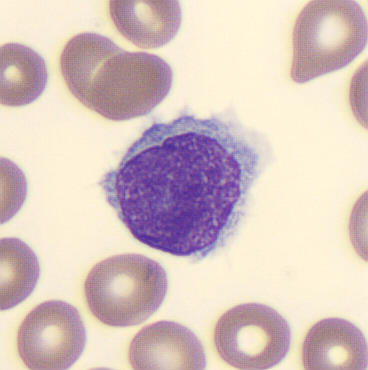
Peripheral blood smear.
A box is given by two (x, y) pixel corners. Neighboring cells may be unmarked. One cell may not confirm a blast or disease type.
Mantle cell lymphoma cell: (98, 110)-(261, 262)